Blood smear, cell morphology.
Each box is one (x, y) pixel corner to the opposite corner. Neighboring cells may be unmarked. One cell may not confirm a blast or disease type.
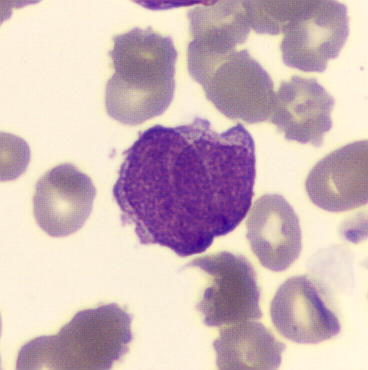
Acute promyelocytic leukemia (AML-M3) cell: (111, 117) to (258, 259)